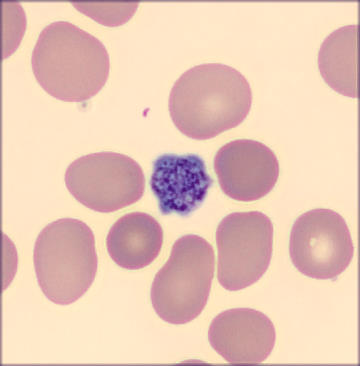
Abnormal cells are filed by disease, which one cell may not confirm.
Peripheral blood smear.
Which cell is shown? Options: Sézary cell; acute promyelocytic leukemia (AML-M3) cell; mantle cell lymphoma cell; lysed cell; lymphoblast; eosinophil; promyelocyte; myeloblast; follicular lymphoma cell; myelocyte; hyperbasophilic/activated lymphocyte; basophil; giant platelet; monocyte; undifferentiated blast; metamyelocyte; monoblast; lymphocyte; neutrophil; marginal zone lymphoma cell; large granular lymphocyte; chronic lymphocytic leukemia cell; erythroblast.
The cell is a giant platelet.